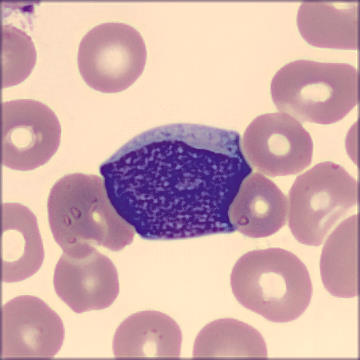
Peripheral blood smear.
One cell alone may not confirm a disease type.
The cell is an undifferentiated blast.